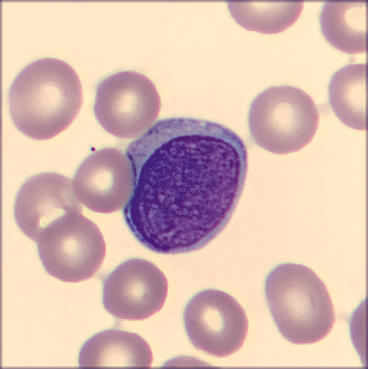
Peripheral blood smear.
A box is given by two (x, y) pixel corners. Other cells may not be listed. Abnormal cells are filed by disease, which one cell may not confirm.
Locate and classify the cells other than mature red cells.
Undifferentiated blast: (126, 115)-(255, 257)